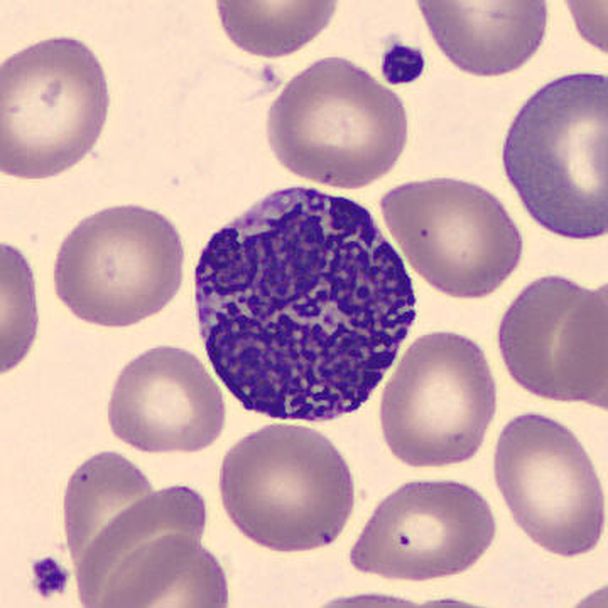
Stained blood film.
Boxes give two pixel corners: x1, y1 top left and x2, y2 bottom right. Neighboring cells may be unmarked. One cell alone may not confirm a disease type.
Basophil: x1=191 y1=178 x2=416 y2=427